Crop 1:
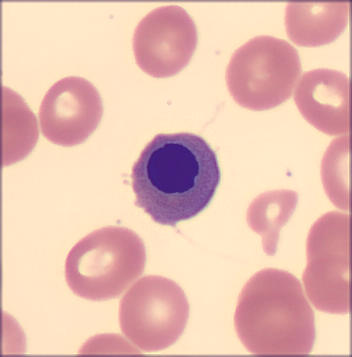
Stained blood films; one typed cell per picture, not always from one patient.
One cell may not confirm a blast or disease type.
Erythroblast.
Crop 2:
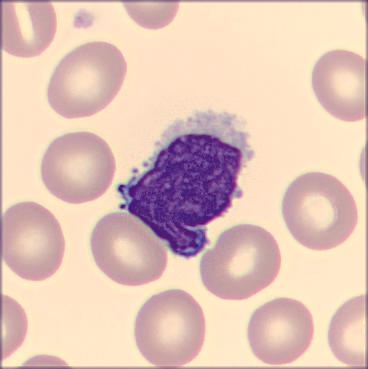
Large granular lymphocyte.